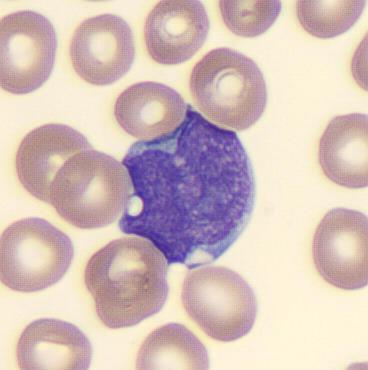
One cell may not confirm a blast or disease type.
Blood smear, cell morphology.
Classified as an undifferentiated blast.